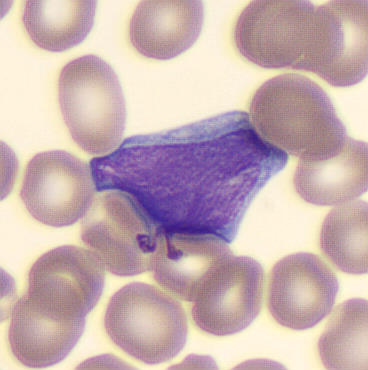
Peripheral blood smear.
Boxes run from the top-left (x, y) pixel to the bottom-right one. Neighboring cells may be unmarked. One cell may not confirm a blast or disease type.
(88, 107) to (287, 258): myeloblast